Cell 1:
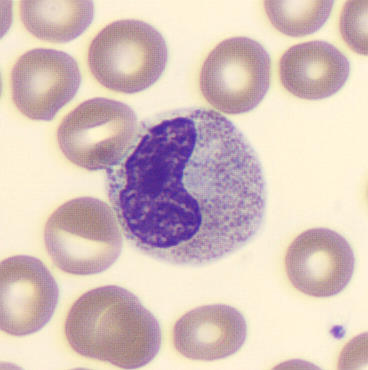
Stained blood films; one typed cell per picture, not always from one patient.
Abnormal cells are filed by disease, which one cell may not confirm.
Metamyelocyte.
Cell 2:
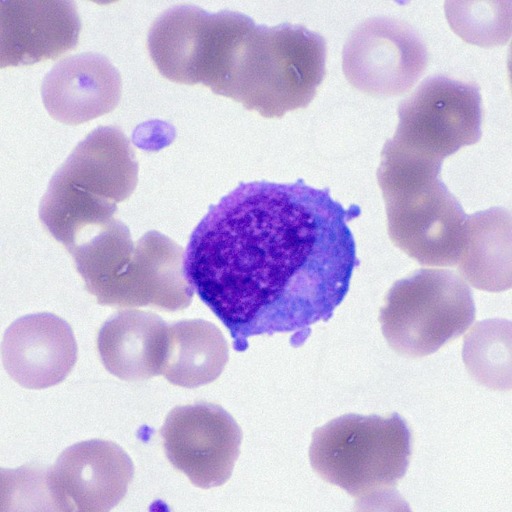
Promyelocyte.
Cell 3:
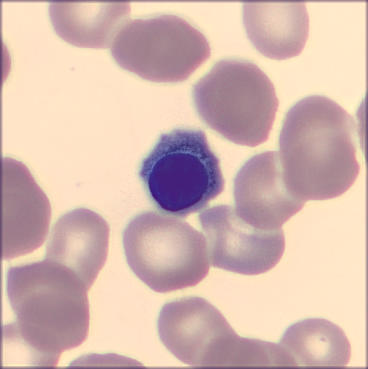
Erythroblast.
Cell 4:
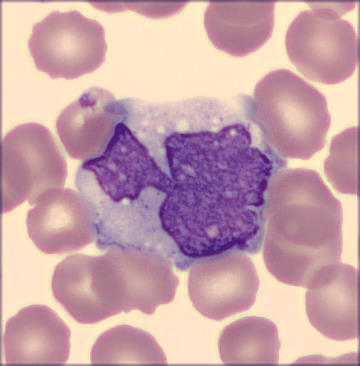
Monocyte.
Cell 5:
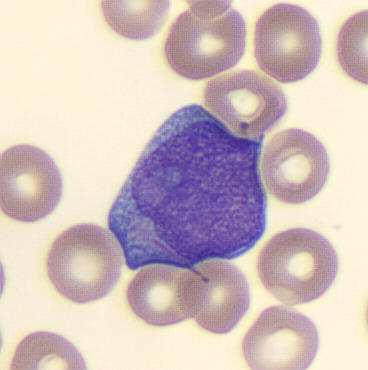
Myeloblast.
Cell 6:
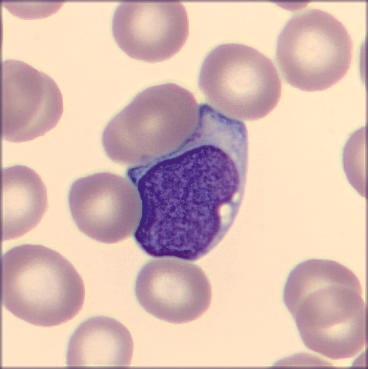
Myeloblast.